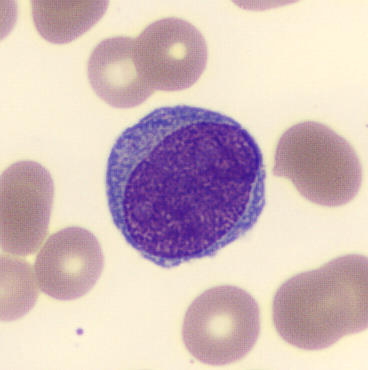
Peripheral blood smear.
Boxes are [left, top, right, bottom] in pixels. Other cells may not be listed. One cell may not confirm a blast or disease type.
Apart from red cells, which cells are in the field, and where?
Monoblast: [101, 103, 268, 268]